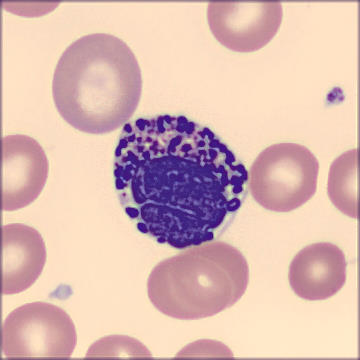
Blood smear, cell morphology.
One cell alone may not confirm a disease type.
Basophil.